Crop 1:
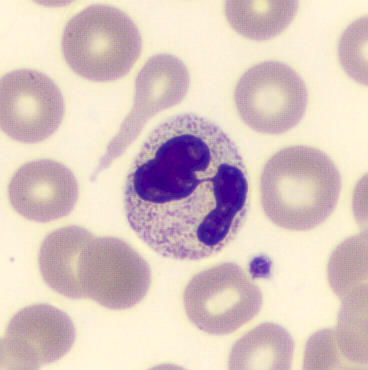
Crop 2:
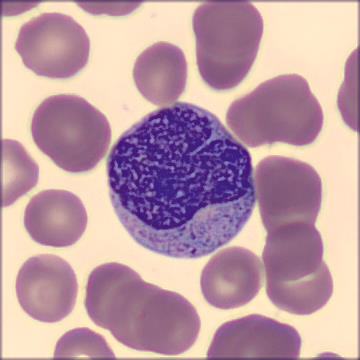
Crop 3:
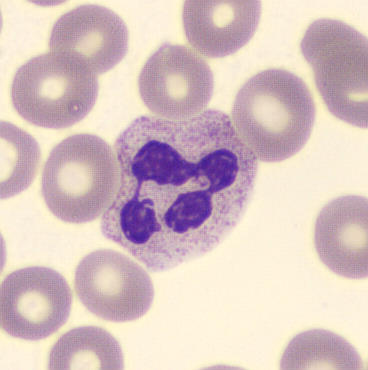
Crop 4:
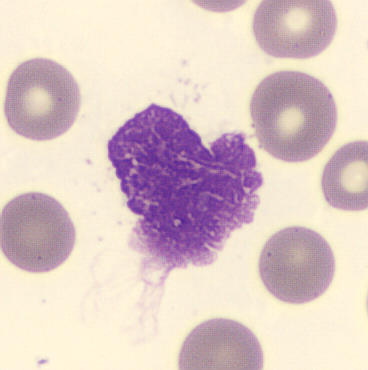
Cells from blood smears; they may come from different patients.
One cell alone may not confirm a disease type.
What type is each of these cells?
Crop 1: neutrophil
Crop 2: acute promyelocytic leukemia (AML-M3) cell
Crop 3: neutrophil
Crop 4: lysed cell